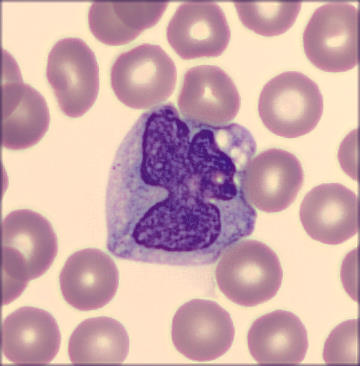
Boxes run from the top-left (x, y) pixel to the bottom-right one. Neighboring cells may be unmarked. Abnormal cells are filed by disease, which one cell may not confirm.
Peripheral blood smear.
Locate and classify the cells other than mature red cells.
Monocyte: (101, 103) to (258, 268)